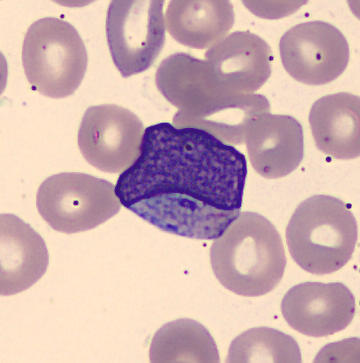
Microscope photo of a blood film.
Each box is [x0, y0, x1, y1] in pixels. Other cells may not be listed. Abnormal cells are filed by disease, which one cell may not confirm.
Myeloblast: [114, 120, 249, 241]